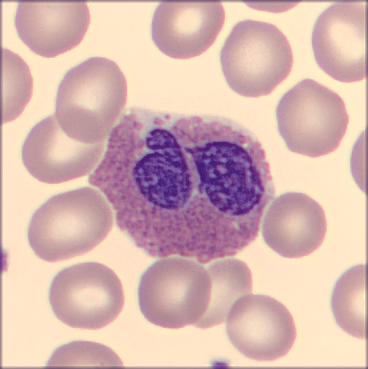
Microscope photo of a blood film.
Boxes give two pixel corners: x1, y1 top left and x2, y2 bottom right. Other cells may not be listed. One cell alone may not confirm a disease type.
Eosinophil: x1=90 y1=104 x2=272 y2=264